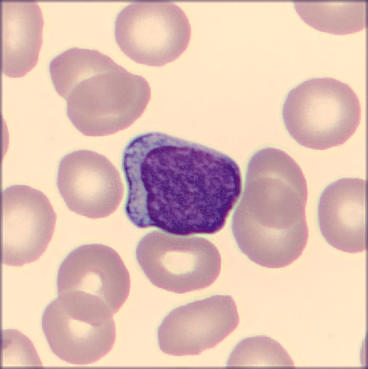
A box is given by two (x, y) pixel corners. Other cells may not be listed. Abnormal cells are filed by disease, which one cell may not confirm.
Microscope photo of a blood film.
(121, 129)-(241, 236): lymphocyte